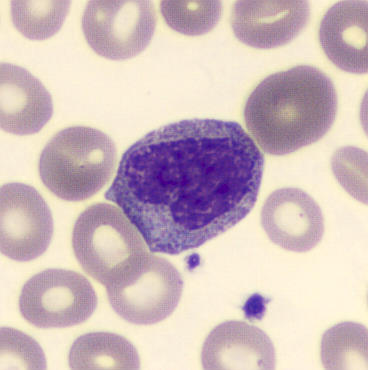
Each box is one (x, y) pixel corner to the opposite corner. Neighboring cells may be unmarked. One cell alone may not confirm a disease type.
Peripheral blood smear.
Metamyelocyte: (107, 113) to (267, 255)